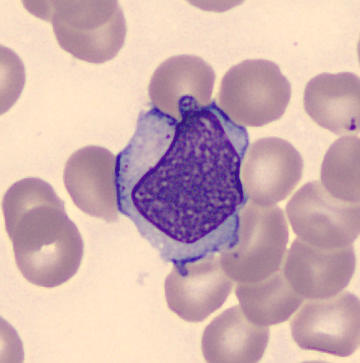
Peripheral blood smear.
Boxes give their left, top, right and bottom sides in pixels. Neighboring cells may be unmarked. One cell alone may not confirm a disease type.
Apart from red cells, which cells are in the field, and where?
Hyperbasophilic/activated lymphocyte: left=111, top=93, right=251, bottom=274